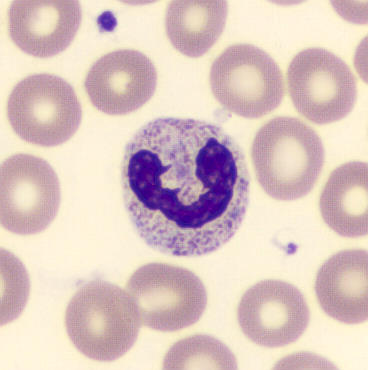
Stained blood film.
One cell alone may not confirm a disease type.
Classified as a neutrophil.